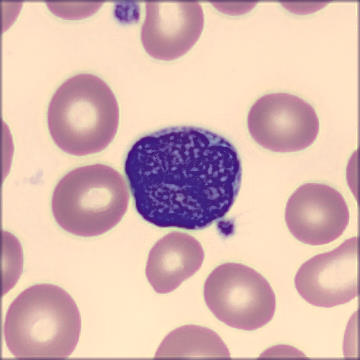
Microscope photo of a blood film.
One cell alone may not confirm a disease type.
Classified as a lymphoblast.